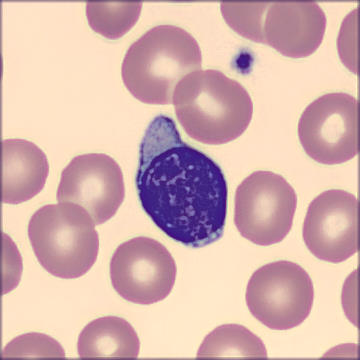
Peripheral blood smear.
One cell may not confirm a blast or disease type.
Cell type: chronic lymphocytic leukemia cell.